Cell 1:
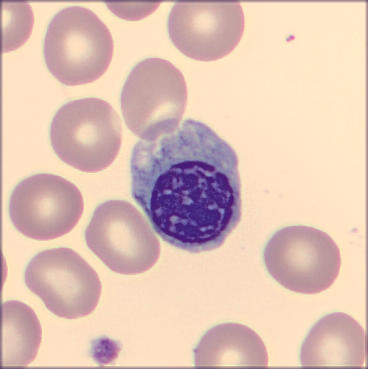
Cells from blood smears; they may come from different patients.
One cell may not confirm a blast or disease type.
Erythroblast.
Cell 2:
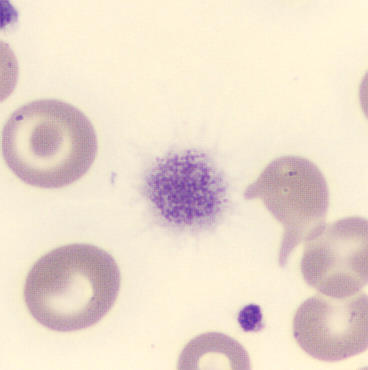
Giant platelet.
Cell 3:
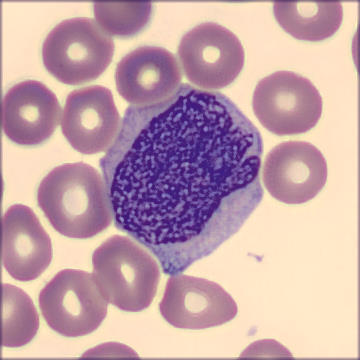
Acute promyelocytic leukemia (AML-M3) cell.